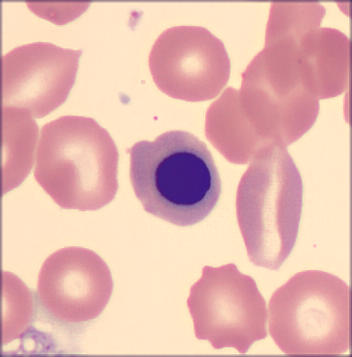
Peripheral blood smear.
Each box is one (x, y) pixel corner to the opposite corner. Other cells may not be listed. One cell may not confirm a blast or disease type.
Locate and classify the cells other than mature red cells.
Erythroblast: (128, 130) to (222, 226)